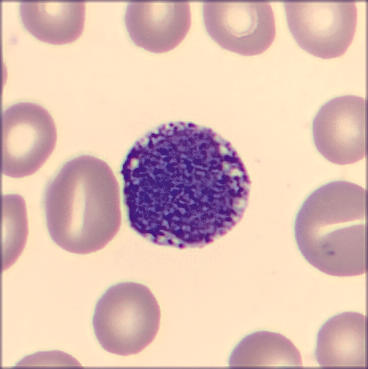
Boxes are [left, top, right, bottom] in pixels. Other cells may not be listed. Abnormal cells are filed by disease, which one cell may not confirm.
Blood smear, cell morphology.
Basophil: [119, 118, 252, 249]